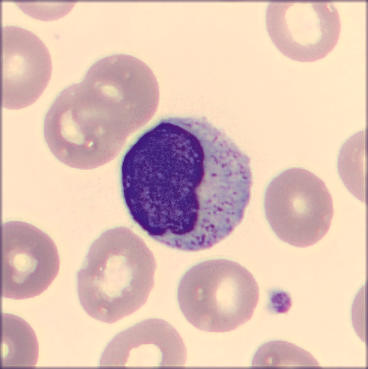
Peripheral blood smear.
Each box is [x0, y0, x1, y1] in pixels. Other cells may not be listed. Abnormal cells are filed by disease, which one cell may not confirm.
[118, 114, 253, 253]: large granular lymphocyte